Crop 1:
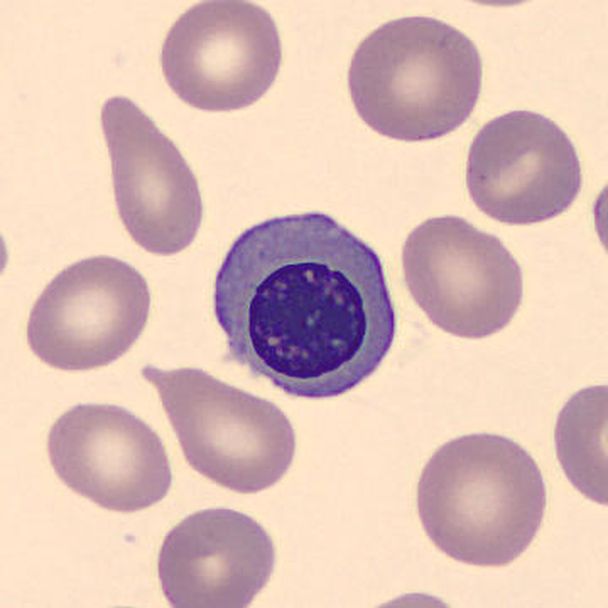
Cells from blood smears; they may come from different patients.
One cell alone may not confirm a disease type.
Erythroblast.
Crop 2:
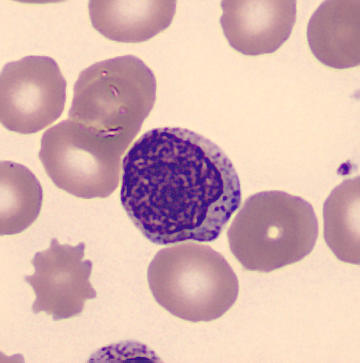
Myelocyte.
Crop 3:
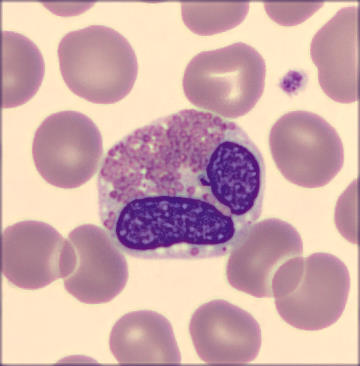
Eosinophil.
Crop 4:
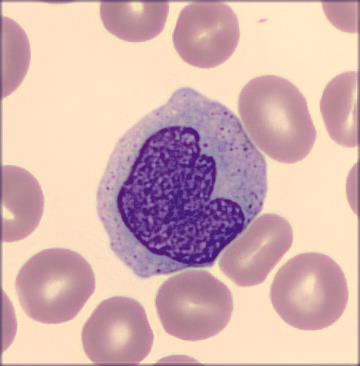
Monocyte.